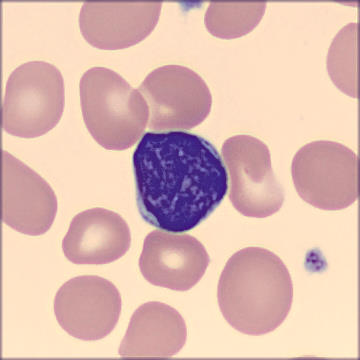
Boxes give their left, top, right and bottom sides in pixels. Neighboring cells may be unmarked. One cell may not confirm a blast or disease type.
Peripheral blood smear.
left=131, top=129, right=228, bottom=232: chronic lymphocytic leukemia cell